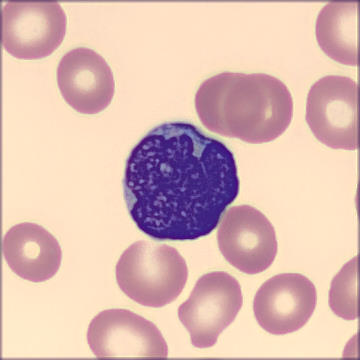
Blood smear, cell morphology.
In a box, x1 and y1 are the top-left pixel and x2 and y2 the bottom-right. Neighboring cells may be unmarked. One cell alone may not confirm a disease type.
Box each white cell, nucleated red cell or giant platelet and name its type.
Undifferentiated blast: x1=121 y1=119 x2=240 y2=241